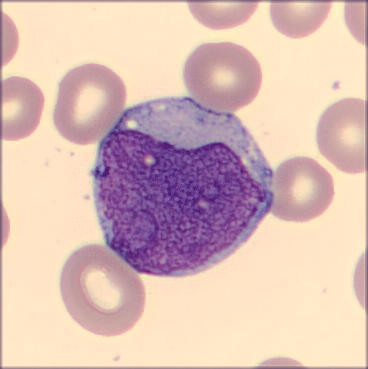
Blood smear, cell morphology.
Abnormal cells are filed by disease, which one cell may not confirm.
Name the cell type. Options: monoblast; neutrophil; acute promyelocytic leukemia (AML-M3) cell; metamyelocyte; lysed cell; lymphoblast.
Monoblast.